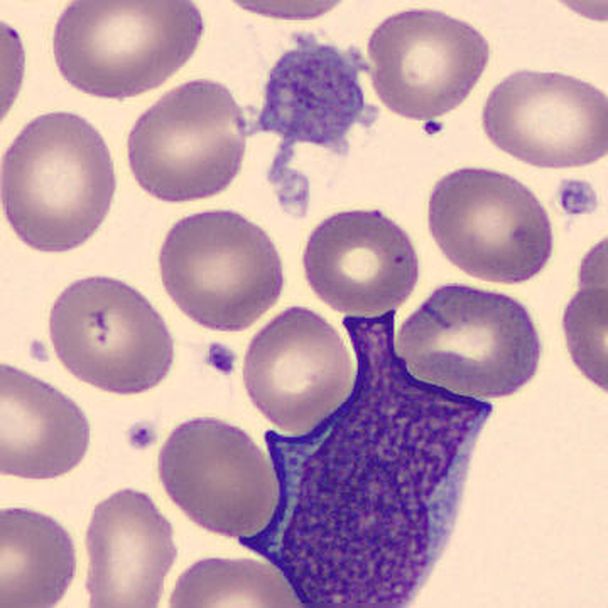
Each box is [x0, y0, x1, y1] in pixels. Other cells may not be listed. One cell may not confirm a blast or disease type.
Blood smear, cell morphology.
[260, 38, 369, 155]: giant platelet